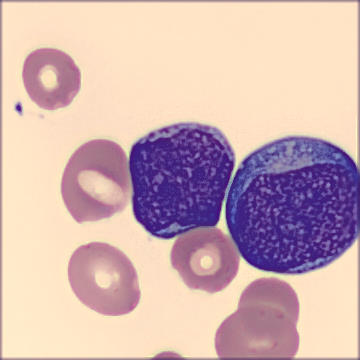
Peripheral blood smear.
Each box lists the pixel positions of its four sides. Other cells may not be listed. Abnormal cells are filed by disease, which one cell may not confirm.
Lymphoblast: left=128, top=119, right=236, bottom=240
Lymphoblast: left=224, top=133, right=359, bottom=277